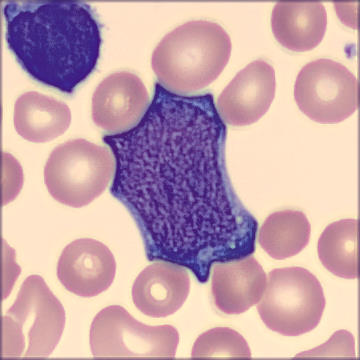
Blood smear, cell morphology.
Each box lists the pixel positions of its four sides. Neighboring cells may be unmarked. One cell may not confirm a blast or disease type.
Lymphocyte: left=2, top=0, right=104, bottom=128
Lymphoblast: left=100, top=82, right=254, bottom=282